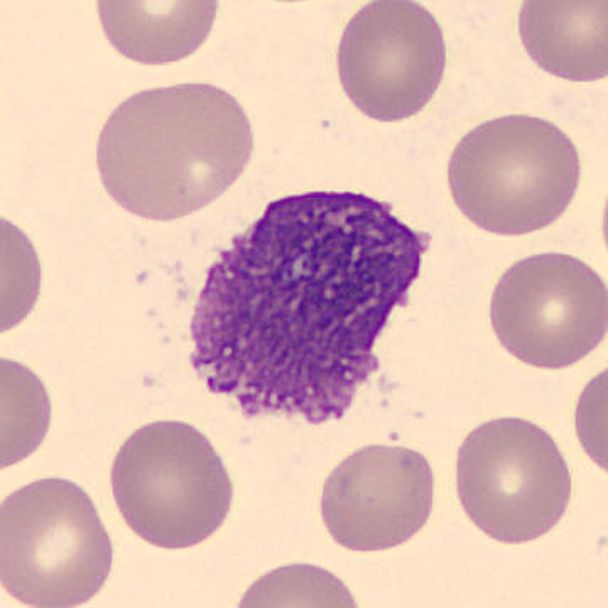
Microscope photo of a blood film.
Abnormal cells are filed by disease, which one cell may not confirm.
This is a lysed cell.